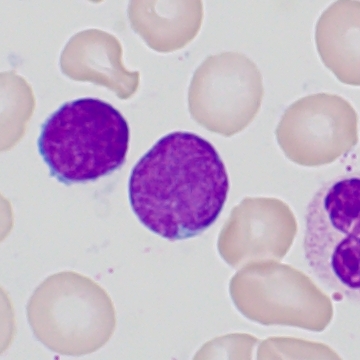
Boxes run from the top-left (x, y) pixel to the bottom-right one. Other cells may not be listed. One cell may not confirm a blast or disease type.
Stained blood film.
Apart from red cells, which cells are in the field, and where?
Follicular lymphoma cell: (35, 94) to (130, 186)
Follicular lymphoma cell: (125, 128) to (232, 243)
Neutrophil: (295, 178) to (360, 296)
3 cells are marked: follicular lymphoma cell (2) and neutrophil (1).